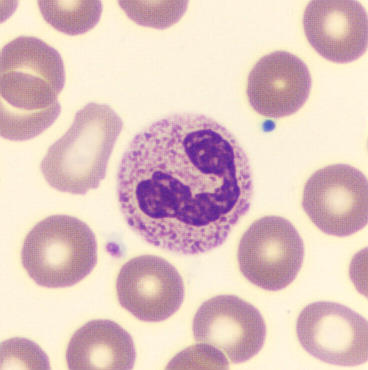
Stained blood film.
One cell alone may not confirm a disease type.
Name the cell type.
Neutrophil.